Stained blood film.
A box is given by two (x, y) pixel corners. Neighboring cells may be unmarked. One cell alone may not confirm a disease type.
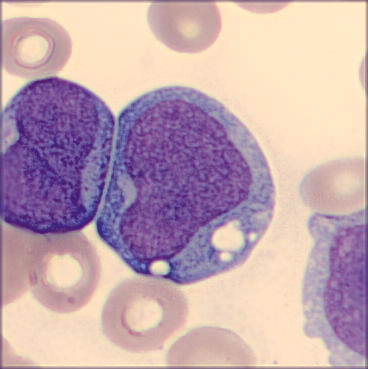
Monoblast: (1, 77)-(116, 236)
Monoblast: (98, 84)-(273, 287)